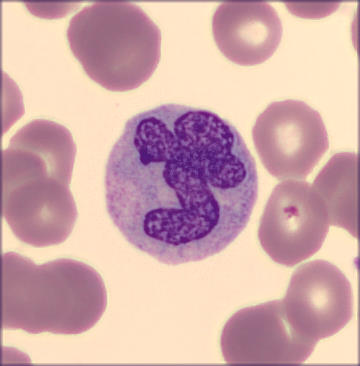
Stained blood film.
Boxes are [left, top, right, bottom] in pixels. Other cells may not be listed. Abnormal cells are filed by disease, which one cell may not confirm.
Monocyte: [102, 101, 258, 265]